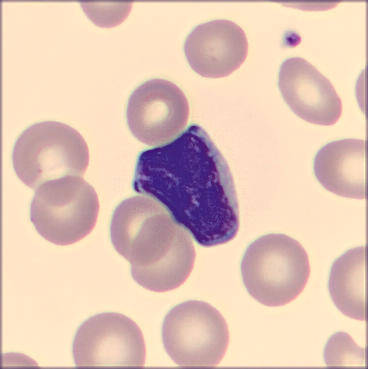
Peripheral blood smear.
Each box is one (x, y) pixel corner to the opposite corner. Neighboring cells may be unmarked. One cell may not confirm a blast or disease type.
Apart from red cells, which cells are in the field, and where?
Chronic lymphocytic leukemia cell: (131, 122) to (241, 247)